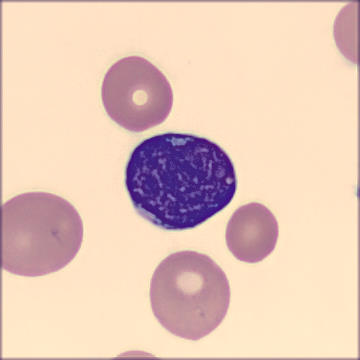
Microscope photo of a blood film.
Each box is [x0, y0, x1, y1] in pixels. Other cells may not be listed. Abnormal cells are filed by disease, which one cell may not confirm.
Lymphoblast: [124, 130, 237, 232]